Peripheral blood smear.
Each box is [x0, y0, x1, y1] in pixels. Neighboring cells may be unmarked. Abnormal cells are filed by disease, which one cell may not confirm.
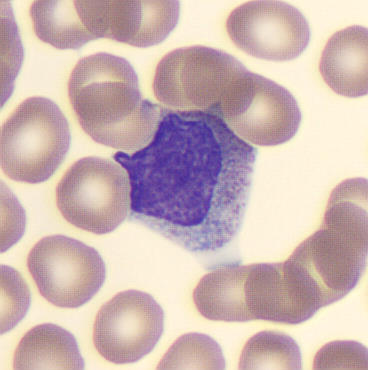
Myelocyte: [114, 101, 259, 257]